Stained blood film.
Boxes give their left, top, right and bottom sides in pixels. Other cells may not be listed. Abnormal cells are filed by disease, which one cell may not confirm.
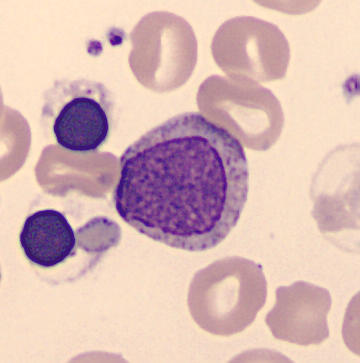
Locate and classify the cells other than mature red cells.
Erythroblast: left=2, top=44, right=111, bottom=150
Erythroblast: left=2, top=176, right=116, bottom=301
Myelocyte: left=112, top=112, right=251, bottom=254
3 cells are marked: erythroblast (2) and myelocyte (1).